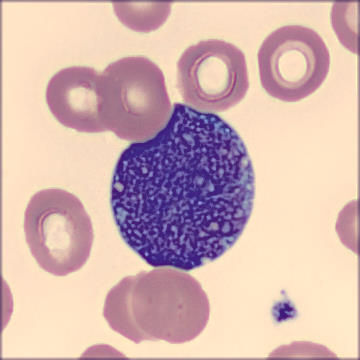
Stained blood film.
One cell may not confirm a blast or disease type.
Classified as an undifferentiated blast.